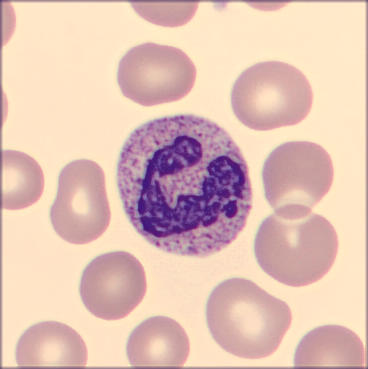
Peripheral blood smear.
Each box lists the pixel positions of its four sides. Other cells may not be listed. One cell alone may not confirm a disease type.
Neutrophil: left=113, top=112, right=254, bottom=260